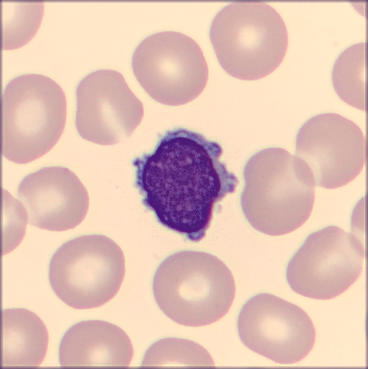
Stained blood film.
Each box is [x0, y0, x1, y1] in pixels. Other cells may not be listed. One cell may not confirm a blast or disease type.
Lymphocyte: [133, 125, 230, 240]